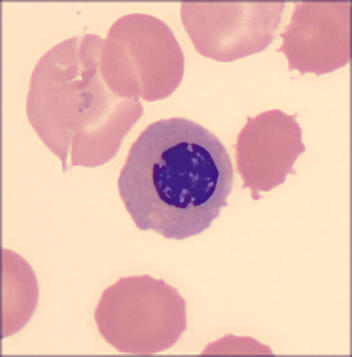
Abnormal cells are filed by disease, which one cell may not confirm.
Stained blood film.
Cell type: erythroblast.